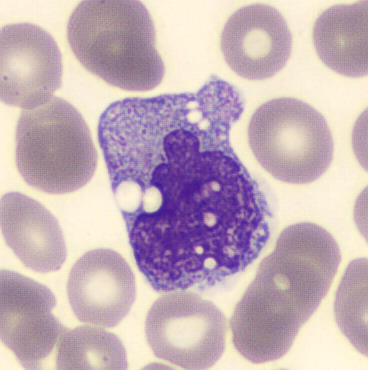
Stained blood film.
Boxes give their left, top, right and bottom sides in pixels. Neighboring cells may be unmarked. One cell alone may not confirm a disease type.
left=100, top=76, right=273, bottom=298: monocyte